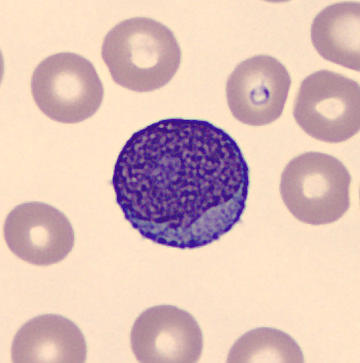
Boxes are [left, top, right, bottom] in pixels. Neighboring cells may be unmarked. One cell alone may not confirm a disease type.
Stained blood film.
[109, 115, 252, 252]: myeloblast